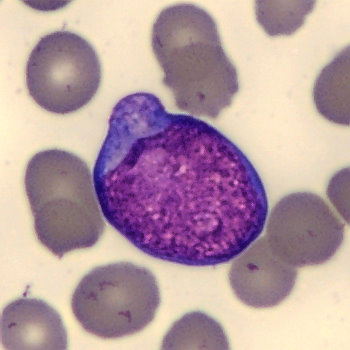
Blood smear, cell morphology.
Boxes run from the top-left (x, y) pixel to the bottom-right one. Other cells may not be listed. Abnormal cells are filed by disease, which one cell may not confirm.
(88, 89) to (270, 270): myeloblast